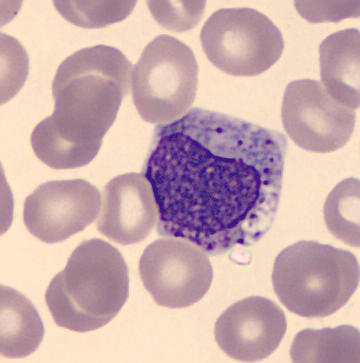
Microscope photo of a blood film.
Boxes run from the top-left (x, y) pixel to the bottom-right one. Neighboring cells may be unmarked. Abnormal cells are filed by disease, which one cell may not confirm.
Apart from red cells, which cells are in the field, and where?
Myelocyte: (139, 106) to (285, 257)